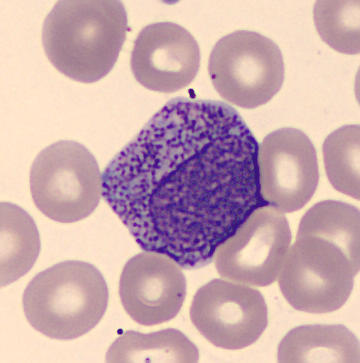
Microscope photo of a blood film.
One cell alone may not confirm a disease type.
Cell type: promyelocyte.